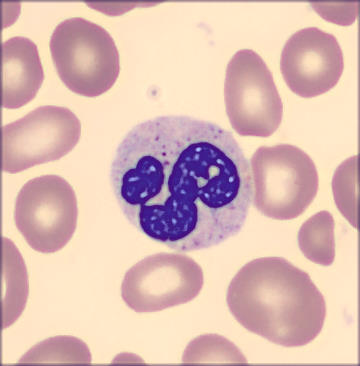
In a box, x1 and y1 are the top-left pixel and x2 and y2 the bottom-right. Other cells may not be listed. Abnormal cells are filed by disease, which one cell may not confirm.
Stained blood film.
x1=109 y1=113 x2=254 y2=255: neutrophil